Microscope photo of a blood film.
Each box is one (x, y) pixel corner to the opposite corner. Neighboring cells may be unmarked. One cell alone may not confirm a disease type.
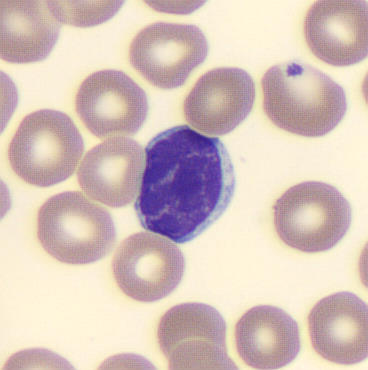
(132, 122) to (237, 244): chronic lymphocytic leukemia cell